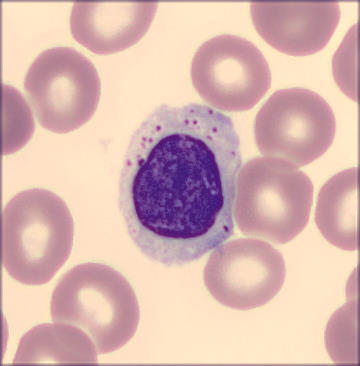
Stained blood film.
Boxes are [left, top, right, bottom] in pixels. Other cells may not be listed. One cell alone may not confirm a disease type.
[116, 104, 241, 266]: large granular lymphocyte